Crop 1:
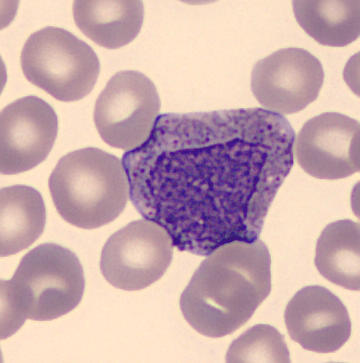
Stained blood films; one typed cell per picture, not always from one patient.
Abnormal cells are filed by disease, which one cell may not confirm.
Myelocyte.
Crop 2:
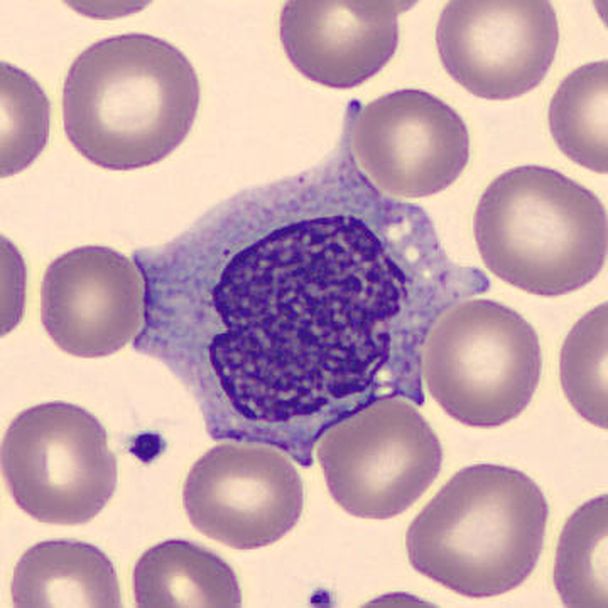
Monocyte.